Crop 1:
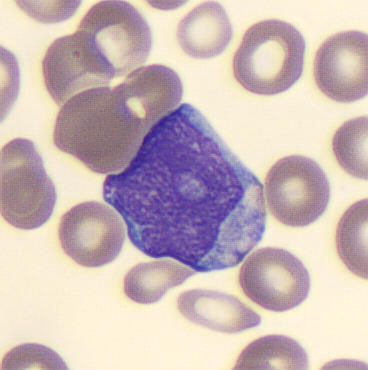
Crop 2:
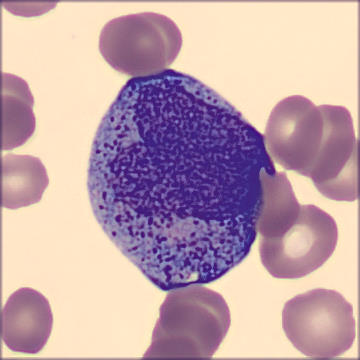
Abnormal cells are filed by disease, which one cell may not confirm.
Cells from blood smears; they may come from different patients.
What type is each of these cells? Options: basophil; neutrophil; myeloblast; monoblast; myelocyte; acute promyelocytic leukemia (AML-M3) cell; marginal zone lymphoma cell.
Crop 1: myeloblast
Crop 2: acute promyelocytic leukemia (AML-M3) cell